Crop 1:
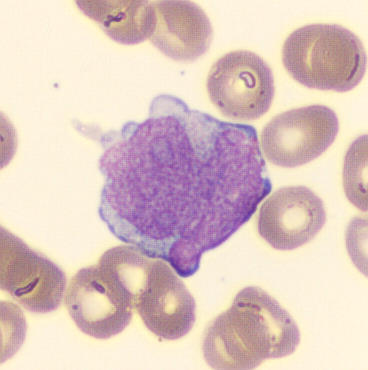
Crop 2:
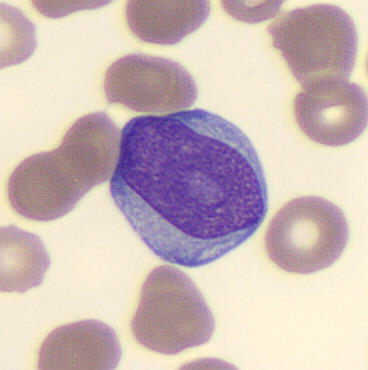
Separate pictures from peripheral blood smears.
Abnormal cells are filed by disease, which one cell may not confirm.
Crop 1: acute promyelocytic leukemia (AML-M3) cell
Crop 2: undifferentiated blast